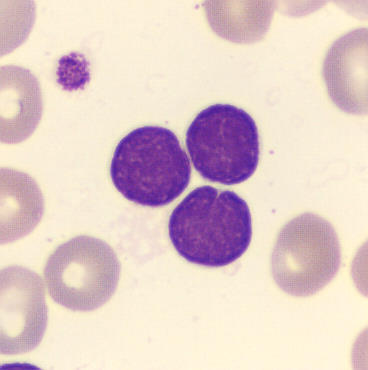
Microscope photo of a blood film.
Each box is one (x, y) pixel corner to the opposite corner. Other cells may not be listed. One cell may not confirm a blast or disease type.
(108, 122) to (189, 206): follicular lymphoma cell
(166, 184) to (255, 269): follicular lymphoma cell
(185, 100) to (263, 185): follicular lymphoma cell
3 cells are marked: follicular lymphoma cell (3).